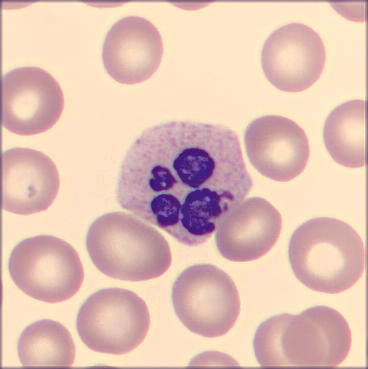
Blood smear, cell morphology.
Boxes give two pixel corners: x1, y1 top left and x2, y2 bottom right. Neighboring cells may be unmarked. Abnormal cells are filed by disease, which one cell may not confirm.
x1=115 y1=117 x2=250 y2=247: neutrophil